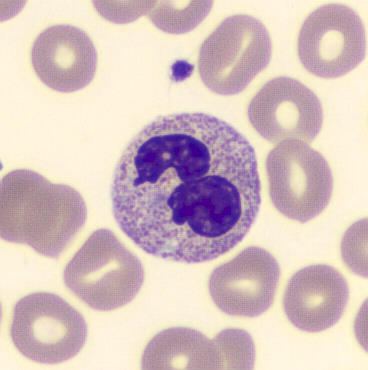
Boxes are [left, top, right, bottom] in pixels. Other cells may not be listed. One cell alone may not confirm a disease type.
Blood smear, cell morphology.
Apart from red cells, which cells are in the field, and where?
Neutrophil: [109, 110, 263, 266]